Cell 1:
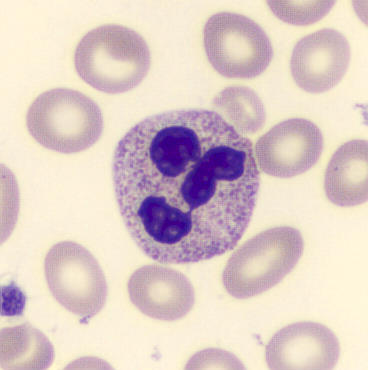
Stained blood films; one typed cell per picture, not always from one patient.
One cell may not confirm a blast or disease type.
Neutrophil.
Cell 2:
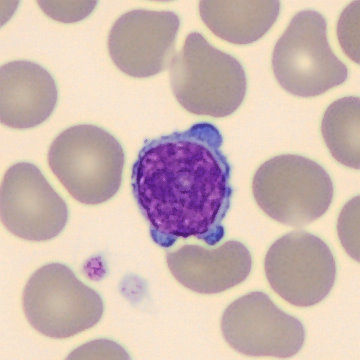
Lymphocyte.
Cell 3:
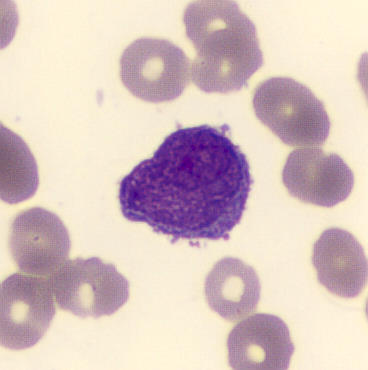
Acute promyelocytic leukemia (AML-M3) cell.
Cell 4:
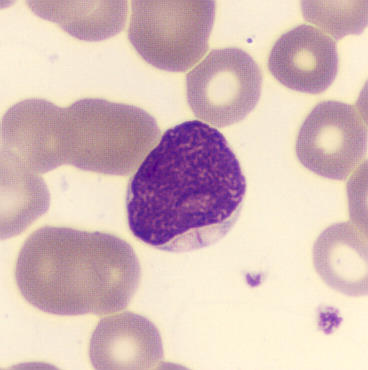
Myeloblast.
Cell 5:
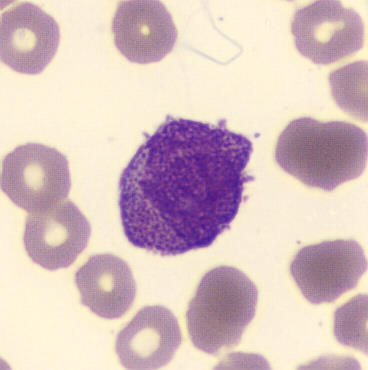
Acute promyelocytic leukemia (AML-M3) cell.
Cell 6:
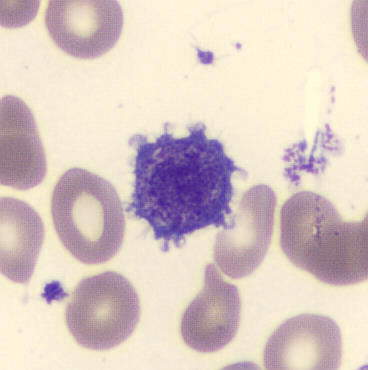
Giant platelet.